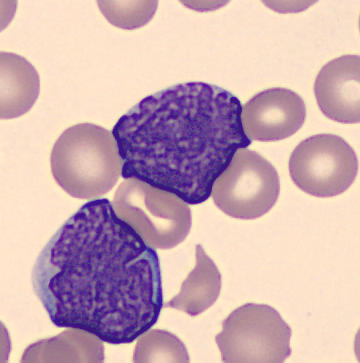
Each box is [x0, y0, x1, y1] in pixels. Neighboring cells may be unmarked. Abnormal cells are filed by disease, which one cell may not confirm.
Blood smear, cell morphology.
Lymphoblast: [30, 196, 165, 345]
Lymphoblast: [111, 78, 249, 206]